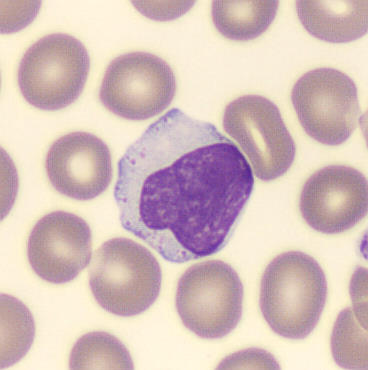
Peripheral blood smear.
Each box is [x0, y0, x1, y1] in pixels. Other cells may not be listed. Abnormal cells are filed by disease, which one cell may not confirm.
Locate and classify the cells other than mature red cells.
Large granular lymphocyte: [111, 107, 254, 265]